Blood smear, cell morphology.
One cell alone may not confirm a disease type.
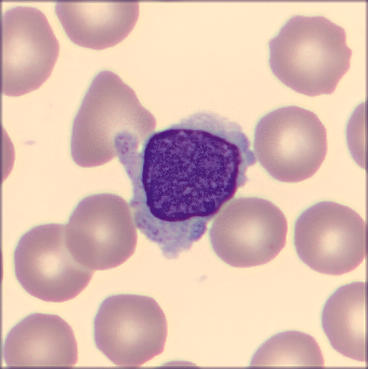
Lymphocyte.